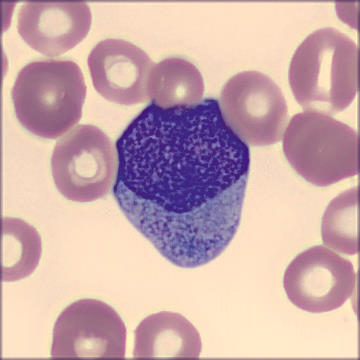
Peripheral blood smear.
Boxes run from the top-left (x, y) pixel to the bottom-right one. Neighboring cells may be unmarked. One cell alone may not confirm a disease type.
Myeloblast: (108, 96) to (253, 269)